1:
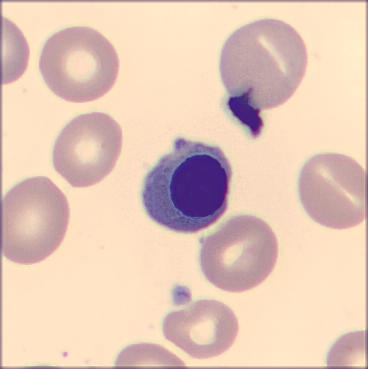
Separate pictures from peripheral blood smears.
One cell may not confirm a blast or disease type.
Erythroblast.
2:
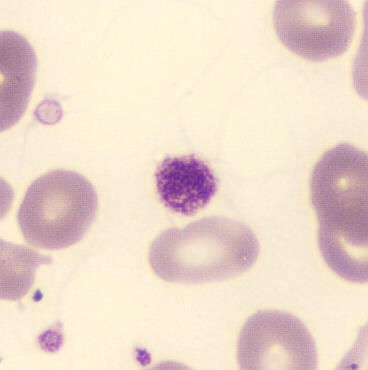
Giant platelet.